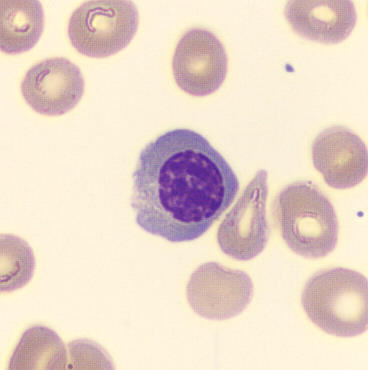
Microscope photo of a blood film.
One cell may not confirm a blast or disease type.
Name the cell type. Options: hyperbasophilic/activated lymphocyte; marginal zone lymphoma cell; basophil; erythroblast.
This is an erythroblast.